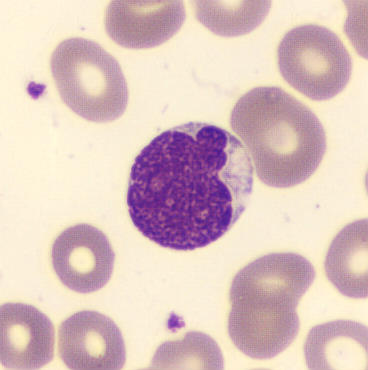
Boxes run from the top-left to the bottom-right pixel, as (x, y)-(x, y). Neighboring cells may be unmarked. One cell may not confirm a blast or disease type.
Microscope photo of a blood film.
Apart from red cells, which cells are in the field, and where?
Myeloblast: (124, 119)-(255, 253)